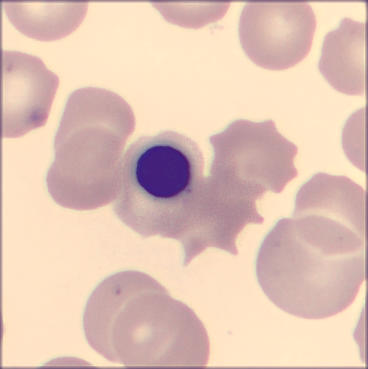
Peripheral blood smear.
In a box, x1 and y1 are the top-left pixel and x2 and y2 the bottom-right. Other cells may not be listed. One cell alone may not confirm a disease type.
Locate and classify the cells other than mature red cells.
Erythroblast: x1=115 y1=129 x2=205 y2=241